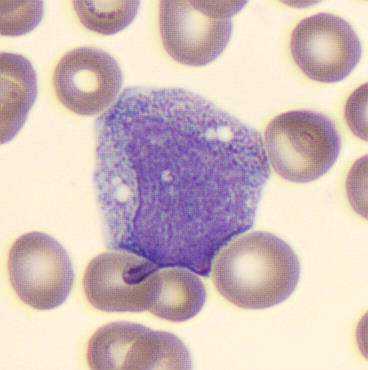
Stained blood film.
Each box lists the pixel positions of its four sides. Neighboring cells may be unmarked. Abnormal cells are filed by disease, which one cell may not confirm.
Promyelocyte: left=89, top=77, right=273, bottom=280